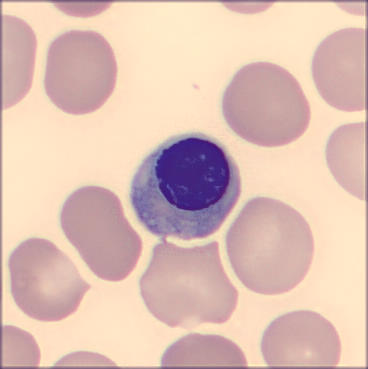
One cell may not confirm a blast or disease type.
Microscope photo of a blood film.
Classified as an erythroblast.